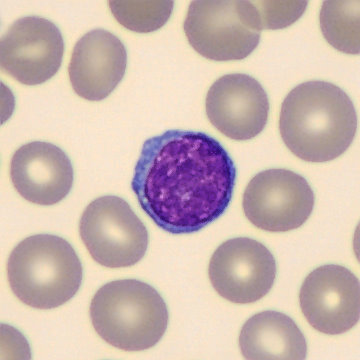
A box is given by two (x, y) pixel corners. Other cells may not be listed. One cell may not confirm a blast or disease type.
Peripheral blood smear.
Lymphocyte: (128, 124)-(239, 235)